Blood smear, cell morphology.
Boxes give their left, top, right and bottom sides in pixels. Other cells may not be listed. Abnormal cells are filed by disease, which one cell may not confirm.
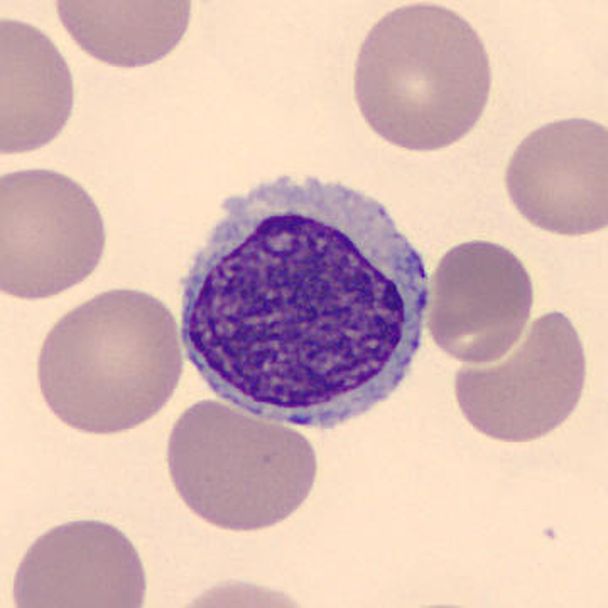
left=177, top=171, right=428, bottom=429: marginal zone lymphoma cell